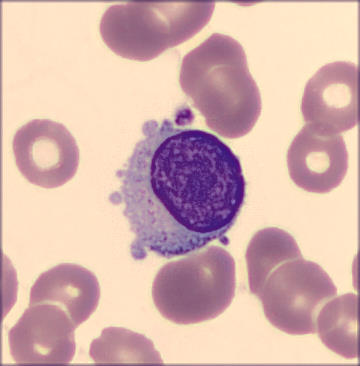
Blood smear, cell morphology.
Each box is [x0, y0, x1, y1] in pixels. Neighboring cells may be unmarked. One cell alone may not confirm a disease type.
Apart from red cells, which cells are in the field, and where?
Large granular lymphocyte: [119, 117, 247, 259]